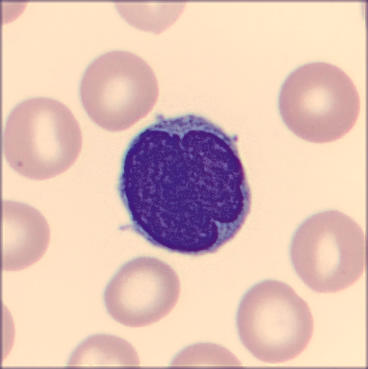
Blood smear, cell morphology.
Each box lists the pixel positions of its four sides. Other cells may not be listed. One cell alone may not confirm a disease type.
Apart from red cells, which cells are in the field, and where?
Sézary cell: left=116, top=109, right=251, bottom=258